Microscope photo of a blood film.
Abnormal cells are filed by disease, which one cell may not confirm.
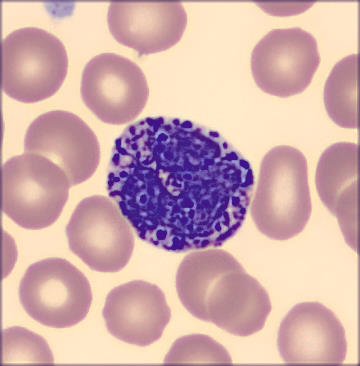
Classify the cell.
The cell is a basophil.